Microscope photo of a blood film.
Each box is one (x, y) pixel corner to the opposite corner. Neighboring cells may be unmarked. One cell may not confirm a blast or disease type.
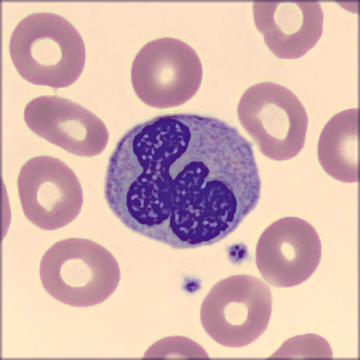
Monocyte: (103, 111) to (262, 252)